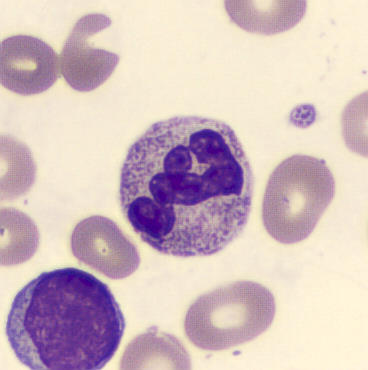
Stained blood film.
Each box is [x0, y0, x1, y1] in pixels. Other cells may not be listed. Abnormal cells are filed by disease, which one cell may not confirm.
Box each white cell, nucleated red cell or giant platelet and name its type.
Lymphocyte: [4, 265, 128, 370]
Neutrophil: [116, 113, 257, 262]